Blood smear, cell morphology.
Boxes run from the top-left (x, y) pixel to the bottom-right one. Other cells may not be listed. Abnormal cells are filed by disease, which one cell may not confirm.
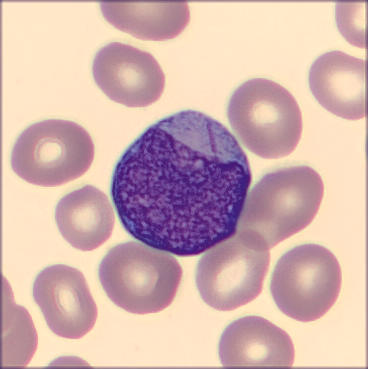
Myeloblast: (107, 106) to (250, 259)